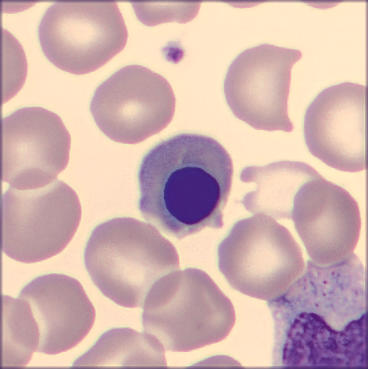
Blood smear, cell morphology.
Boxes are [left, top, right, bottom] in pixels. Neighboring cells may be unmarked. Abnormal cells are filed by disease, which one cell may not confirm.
[135, 133, 233, 237]: erythroblast
[265, 234, 367, 369]: monocyte